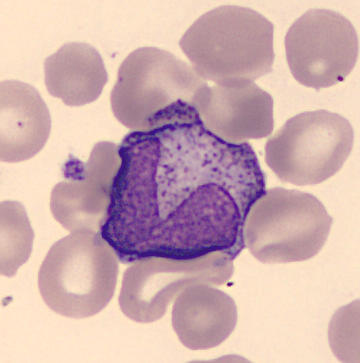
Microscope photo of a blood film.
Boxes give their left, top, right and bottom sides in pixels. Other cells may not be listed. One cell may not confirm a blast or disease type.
Metamyelocyte: left=96, top=94, right=263, bottom=309